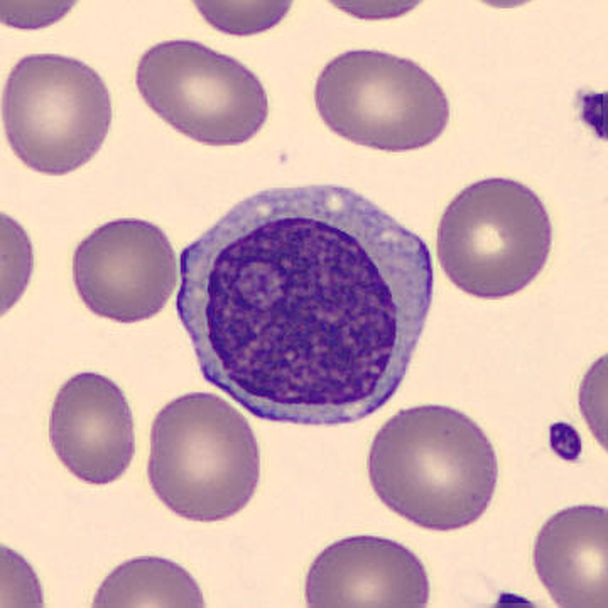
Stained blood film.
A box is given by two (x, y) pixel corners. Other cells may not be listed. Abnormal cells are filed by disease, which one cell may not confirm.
(175, 182)-(436, 428): marginal zone lymphoma cell